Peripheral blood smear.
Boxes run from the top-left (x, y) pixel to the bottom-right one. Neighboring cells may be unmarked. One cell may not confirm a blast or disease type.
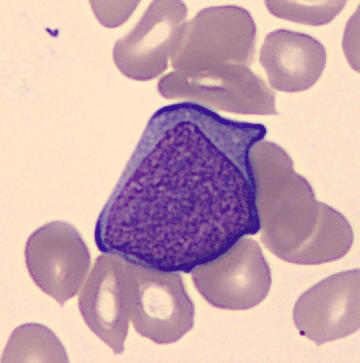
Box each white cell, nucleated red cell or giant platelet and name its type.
Myeloblast: (92, 102) to (266, 274)